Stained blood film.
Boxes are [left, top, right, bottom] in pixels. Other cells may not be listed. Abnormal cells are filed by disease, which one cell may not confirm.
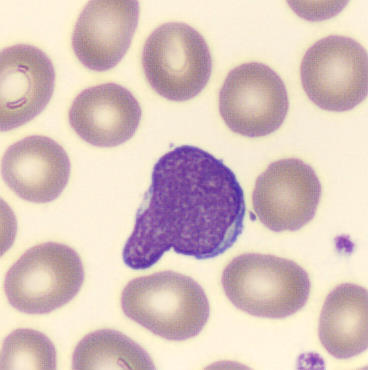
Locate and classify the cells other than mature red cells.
Lymphoblast: [121, 140, 249, 269]